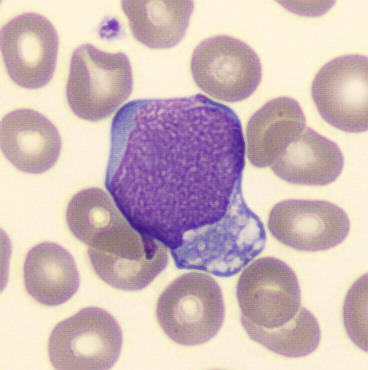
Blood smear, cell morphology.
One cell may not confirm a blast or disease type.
Classified as a myeloblast.